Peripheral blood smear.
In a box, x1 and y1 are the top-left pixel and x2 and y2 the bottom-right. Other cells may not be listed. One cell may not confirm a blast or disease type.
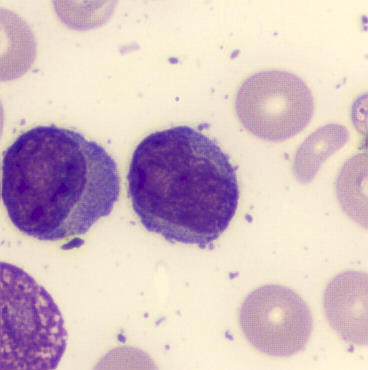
3 cells are marked: lymphoblast (2) and erythroblast (1).
Lymphoblast: x1=0 y1=120 x2=120 y2=244
Erythroblast: x1=0 y1=262 x2=81 y2=370
Lymphoblast: x1=126 y1=122 x2=241 y2=250